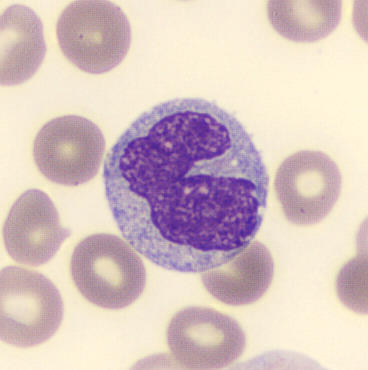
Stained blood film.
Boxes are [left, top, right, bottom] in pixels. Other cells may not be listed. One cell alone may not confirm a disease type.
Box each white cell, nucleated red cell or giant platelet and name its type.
Monocyte: [100, 96, 272, 275]